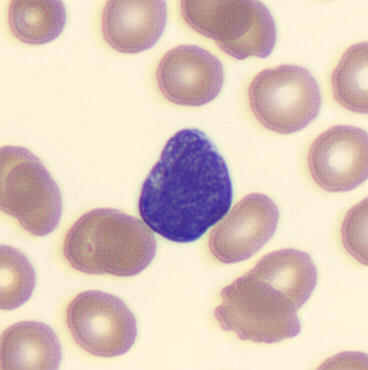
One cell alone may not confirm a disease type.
Stained blood film.
Classified as a lymphoblast.